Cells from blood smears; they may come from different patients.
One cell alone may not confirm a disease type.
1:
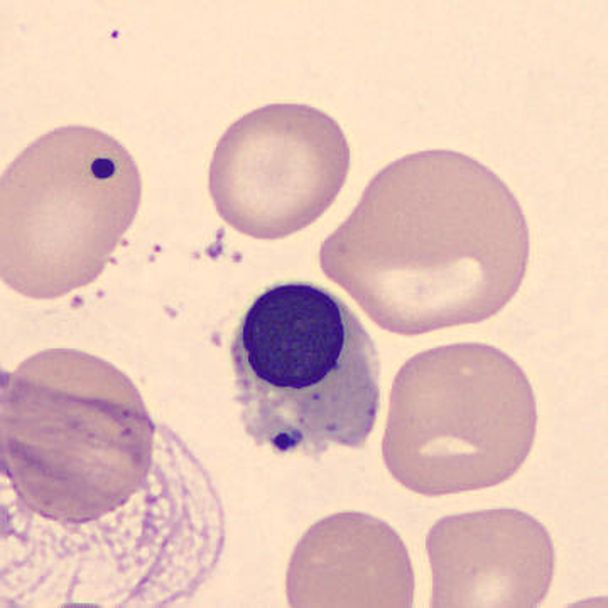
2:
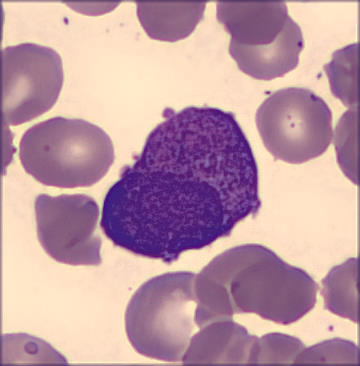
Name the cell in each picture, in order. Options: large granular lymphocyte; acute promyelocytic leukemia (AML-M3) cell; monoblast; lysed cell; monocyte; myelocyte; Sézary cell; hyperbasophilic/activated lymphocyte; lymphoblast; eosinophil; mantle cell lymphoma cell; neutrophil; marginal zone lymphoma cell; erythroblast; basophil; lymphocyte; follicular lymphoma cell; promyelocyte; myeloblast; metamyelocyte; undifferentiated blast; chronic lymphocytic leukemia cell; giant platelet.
1: erythroblast
2: acute promyelocytic leukemia (AML-M3) cell